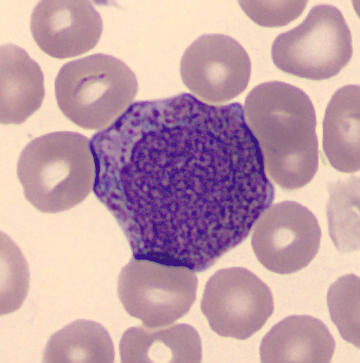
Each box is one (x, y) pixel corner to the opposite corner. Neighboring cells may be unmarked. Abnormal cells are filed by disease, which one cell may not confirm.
Peripheral blood smear.
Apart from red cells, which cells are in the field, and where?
Promyelocyte: (87, 88) to (275, 274)